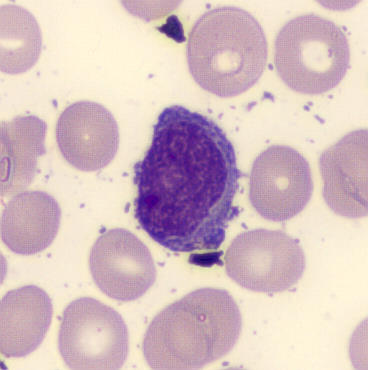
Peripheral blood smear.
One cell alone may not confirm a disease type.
Cell type: lymphoblast.